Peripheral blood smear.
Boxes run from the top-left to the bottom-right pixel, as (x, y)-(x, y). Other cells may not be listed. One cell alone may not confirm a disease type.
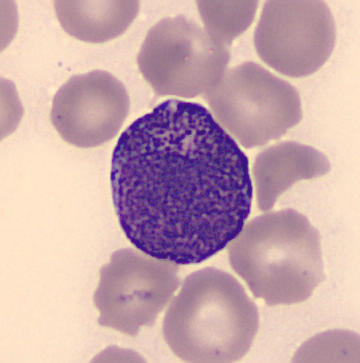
Promyelocyte: (108, 99)-(252, 265)